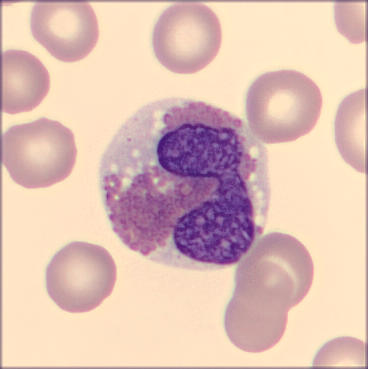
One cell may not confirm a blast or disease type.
Peripheral blood smear.
Classified as an eosinophil.